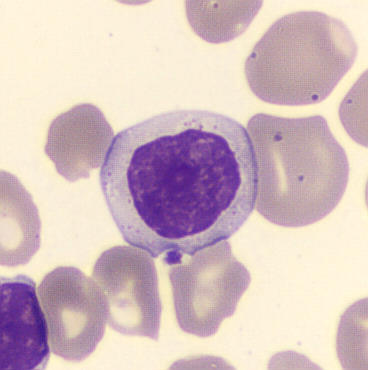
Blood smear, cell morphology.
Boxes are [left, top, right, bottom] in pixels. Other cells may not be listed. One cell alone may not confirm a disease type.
[97, 99, 258, 255]: hyperbasophilic/activated lymphocyte